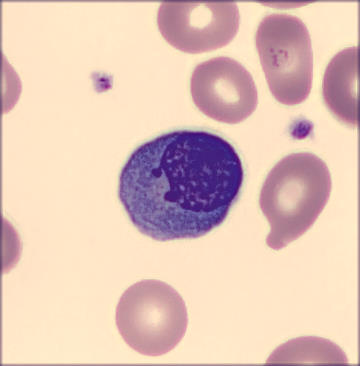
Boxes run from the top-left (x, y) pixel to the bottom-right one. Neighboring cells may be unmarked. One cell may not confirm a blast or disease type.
Peripheral blood smear.
Erythroblast: (116, 126) to (245, 242)